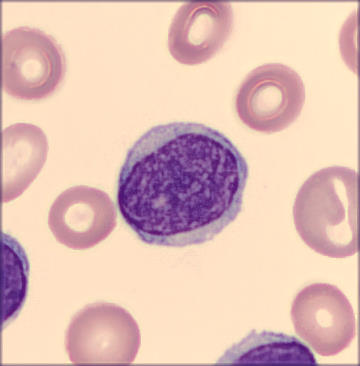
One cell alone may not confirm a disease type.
Blood smear, cell morphology.
Classified as a chronic lymphocytic leukemia cell.